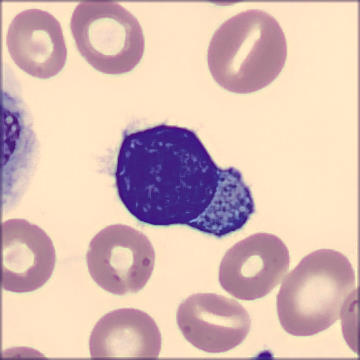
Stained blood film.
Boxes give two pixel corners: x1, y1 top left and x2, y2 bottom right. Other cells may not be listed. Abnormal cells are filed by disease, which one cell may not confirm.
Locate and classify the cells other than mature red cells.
Large granular lymphocyte: x1=112 y1=120 x2=253 y2=238